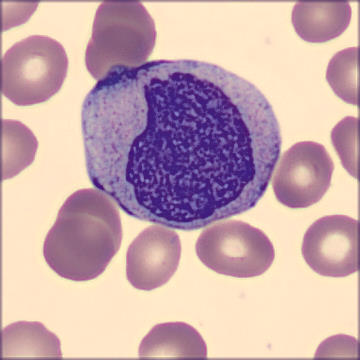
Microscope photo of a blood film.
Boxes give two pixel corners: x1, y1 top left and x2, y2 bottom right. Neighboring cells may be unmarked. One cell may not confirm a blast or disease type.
Acute promyelocytic leukemia (AML-M3) cell: x1=77 y1=56 x2=284 y2=233